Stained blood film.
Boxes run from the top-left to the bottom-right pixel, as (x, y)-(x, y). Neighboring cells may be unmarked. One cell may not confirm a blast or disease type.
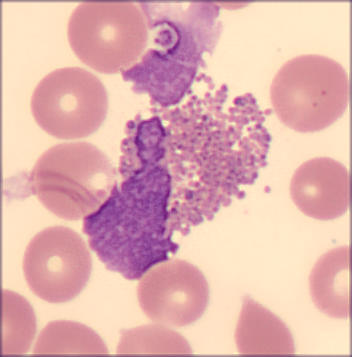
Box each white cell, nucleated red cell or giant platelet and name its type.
Eosinophil: (85, 34)-(268, 280)